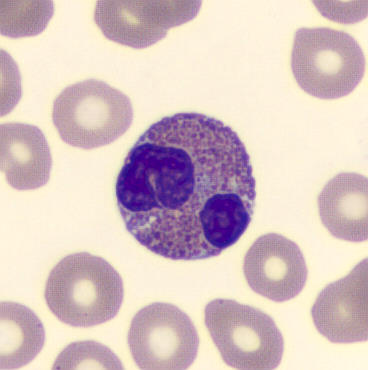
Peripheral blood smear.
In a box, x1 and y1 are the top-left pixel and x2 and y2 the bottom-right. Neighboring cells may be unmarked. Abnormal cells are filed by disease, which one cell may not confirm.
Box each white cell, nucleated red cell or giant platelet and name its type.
Eosinophil: x1=113 y1=109 x2=259 y2=264